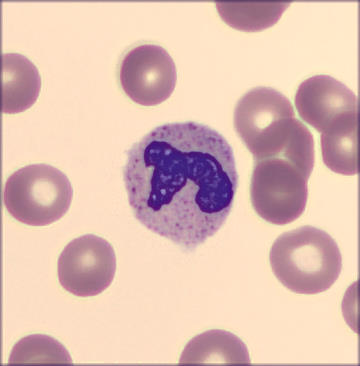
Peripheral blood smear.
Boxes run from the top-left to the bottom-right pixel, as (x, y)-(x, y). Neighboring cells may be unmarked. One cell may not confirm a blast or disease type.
Neutrophil: (123, 119)-(238, 248)